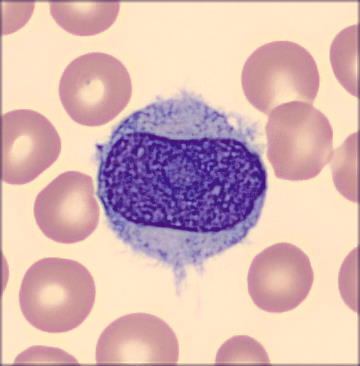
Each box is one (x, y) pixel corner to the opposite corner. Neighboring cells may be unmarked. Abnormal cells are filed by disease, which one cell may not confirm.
Peripheral blood smear.
Marginal zone lymphoma cell: (92, 88) to (271, 275)